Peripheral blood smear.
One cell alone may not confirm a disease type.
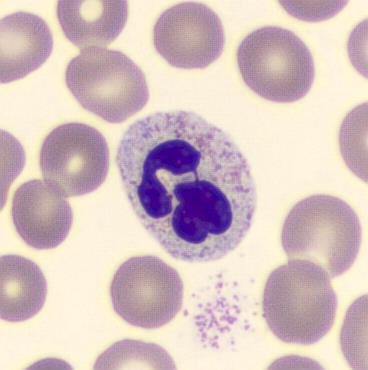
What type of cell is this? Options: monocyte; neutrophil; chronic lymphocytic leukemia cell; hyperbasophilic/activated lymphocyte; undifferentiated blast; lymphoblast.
Neutrophil.